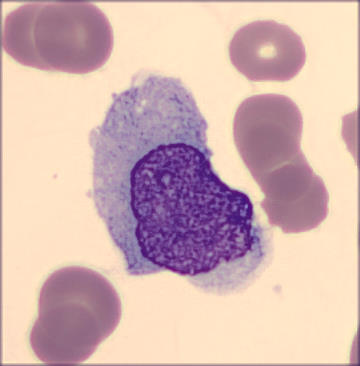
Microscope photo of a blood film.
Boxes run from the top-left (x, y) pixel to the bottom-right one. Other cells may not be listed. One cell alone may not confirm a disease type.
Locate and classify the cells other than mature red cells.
Monocyte: (86, 65) to (262, 295)